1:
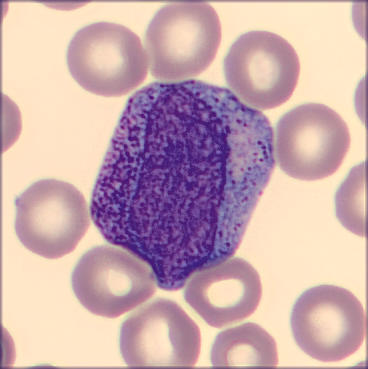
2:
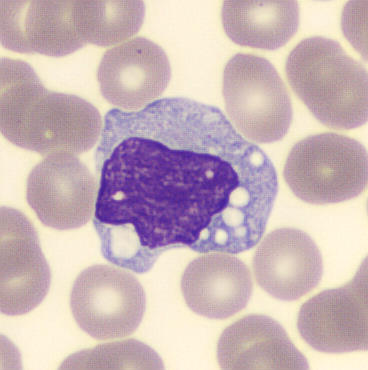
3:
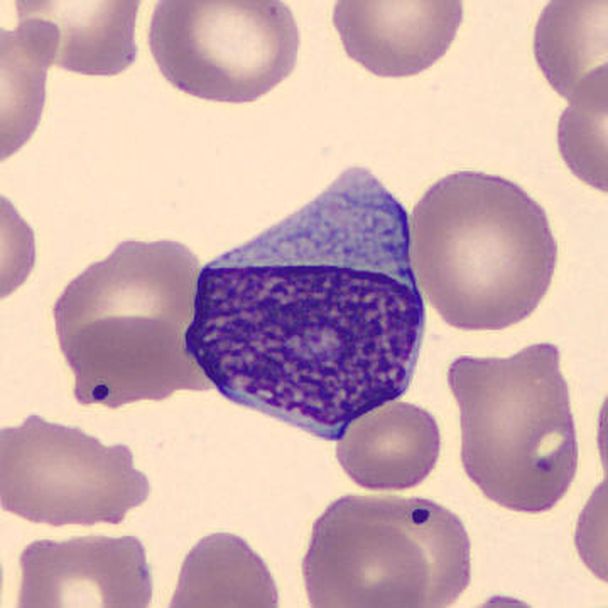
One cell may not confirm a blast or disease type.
Stained blood films; one typed cell per picture, not always from one patient.
1: promyelocyte
2: monocyte
3: myeloblast